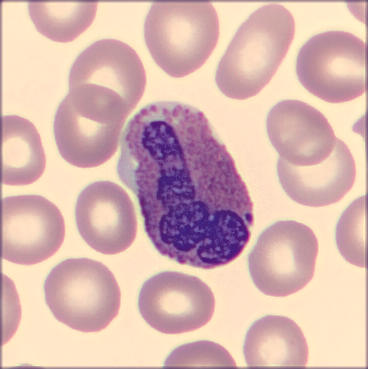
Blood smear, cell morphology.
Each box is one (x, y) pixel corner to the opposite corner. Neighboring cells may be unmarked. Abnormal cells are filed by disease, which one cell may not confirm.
Eosinophil: (118, 100) to (255, 270)